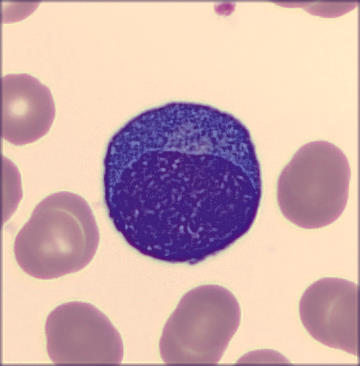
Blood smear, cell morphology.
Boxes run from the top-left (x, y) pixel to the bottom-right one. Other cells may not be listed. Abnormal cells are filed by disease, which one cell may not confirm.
Hyperbasophilic/activated lymphocyte: (99, 99) to (265, 267)